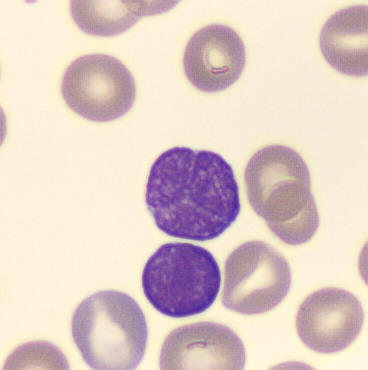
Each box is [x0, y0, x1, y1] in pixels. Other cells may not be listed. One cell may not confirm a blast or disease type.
Stained blood film.
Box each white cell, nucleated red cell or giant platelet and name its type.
Follicular lymphoma cell: [139, 239, 220, 318]
Follicular lymphoma cell: [144, 143, 241, 241]